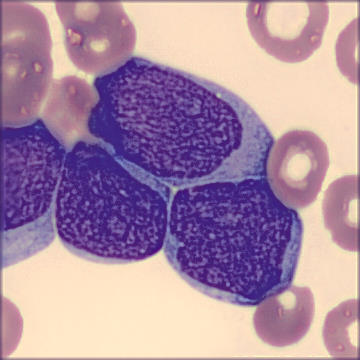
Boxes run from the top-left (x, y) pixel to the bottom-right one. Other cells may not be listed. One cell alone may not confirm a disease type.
Microscope photo of a blood film.
3 cells are marked: undifferentiated blast (3).
Undifferentiated blast: (42, 128) to (160, 256)
Undifferentiated blast: (70, 55) to (276, 162)
Undifferentiated blast: (162, 171) to (304, 308)